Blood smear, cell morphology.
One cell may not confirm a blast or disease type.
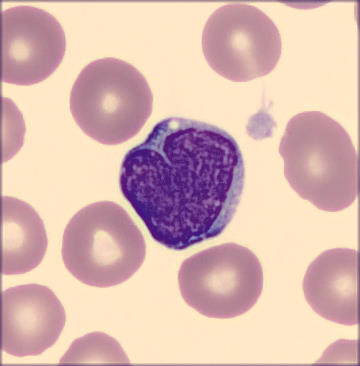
Cell type: follicular lymphoma cell.